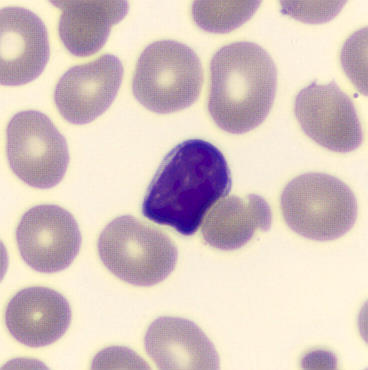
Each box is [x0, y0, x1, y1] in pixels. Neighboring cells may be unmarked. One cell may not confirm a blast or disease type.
Peripheral blood smear.
Chronic lymphocytic leukemia cell: [141, 135, 233, 237]